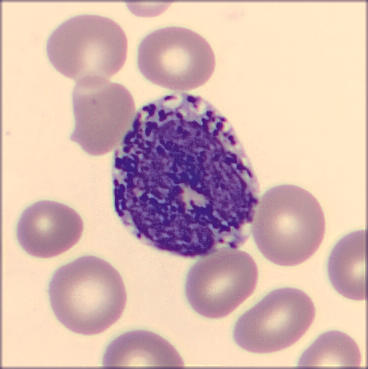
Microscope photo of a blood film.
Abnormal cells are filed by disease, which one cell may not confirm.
Cell type: basophil.